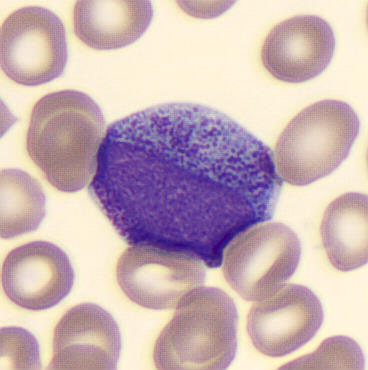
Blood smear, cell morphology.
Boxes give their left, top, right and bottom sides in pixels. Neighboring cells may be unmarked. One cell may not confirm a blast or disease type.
Promyelocyte: left=85, top=94, right=284, bottom=270